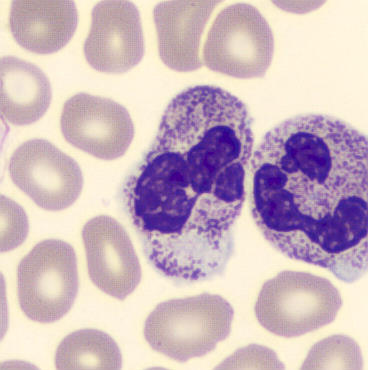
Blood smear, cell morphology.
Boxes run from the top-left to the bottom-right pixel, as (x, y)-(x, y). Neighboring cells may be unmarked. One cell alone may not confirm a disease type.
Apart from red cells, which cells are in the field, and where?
Neutrophil: (122, 82)-(257, 288)
Neutrophil: (245, 110)-(368, 283)